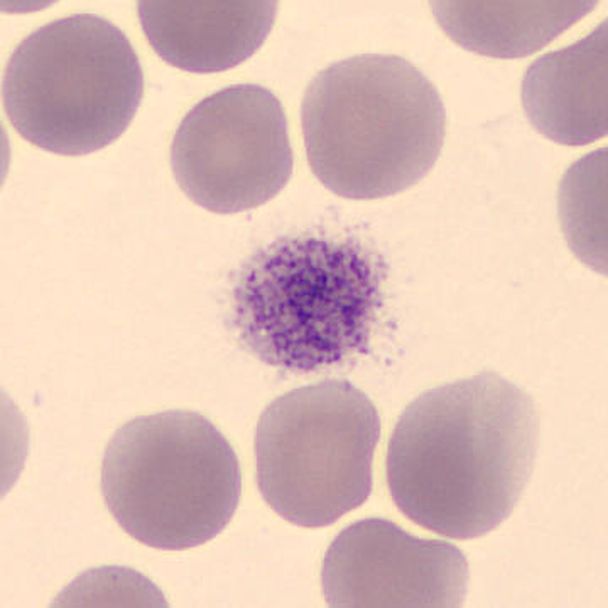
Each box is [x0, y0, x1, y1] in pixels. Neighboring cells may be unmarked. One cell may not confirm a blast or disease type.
Stained blood film.
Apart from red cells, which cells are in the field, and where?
Giant platelet: [229, 225, 387, 379]